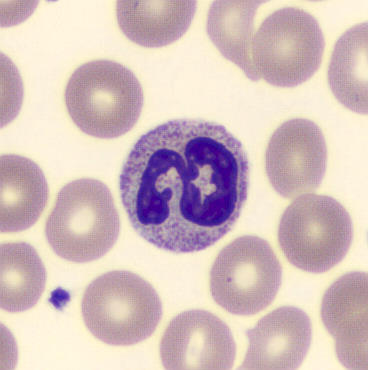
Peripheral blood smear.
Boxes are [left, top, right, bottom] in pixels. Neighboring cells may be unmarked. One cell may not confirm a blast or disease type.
Neutrophil: [116, 115, 254, 257]